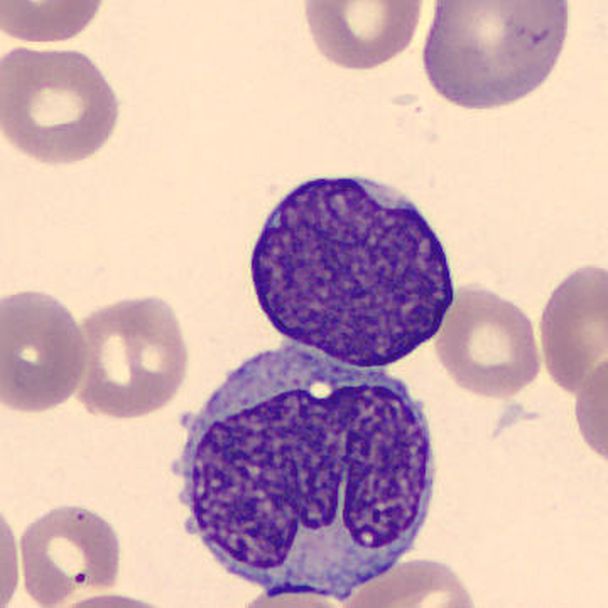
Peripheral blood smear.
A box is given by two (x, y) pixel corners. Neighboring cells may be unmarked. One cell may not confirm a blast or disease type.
(173, 342)-(444, 604): monoblast
(222, 180)-(466, 344): undifferentiated blast